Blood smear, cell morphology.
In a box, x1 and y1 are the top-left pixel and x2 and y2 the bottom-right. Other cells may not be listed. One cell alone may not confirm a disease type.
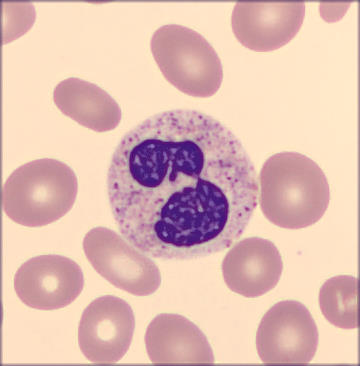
Neutrophil: x1=105 y1=107 x2=258 y2=261